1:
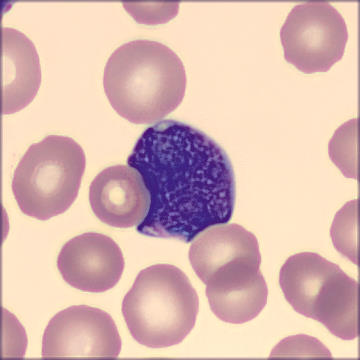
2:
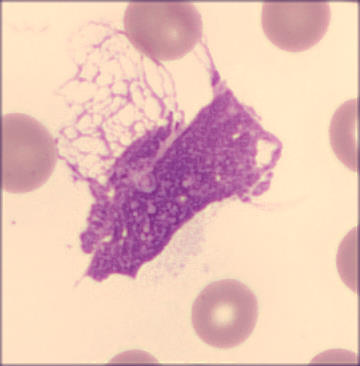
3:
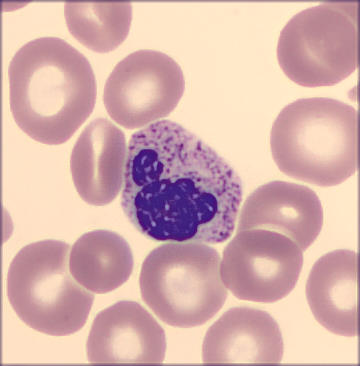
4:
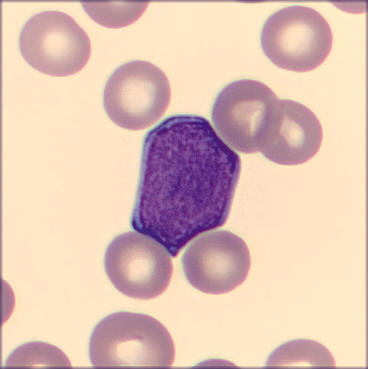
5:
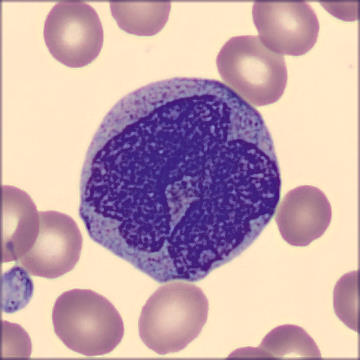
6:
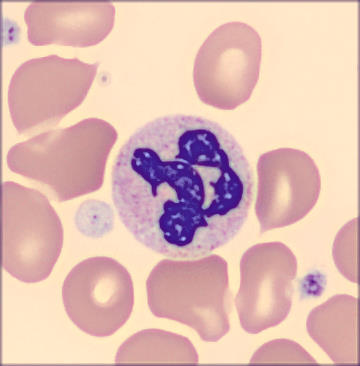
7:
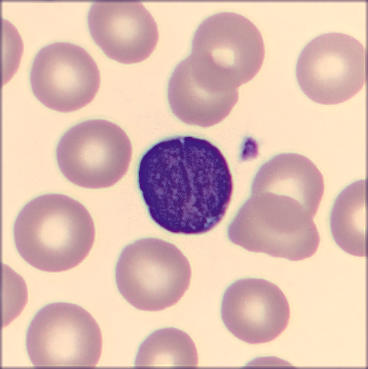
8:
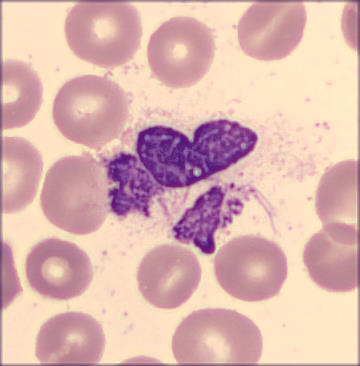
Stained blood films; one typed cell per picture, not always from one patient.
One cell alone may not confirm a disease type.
1: lymphoblast
2: lysed cell
3: neutrophil
4: undifferentiated blast
5: acute promyelocytic leukemia (AML-M3) cell
6: neutrophil
7: follicular lymphoma cell
8: lysed cell